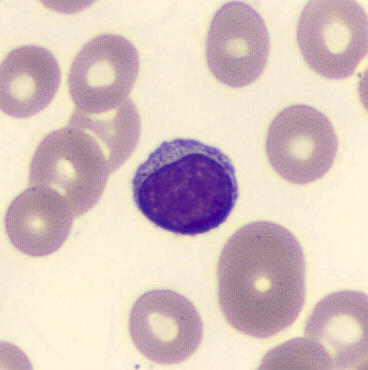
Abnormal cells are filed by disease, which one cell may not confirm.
Peripheral blood smear.
This is a lymphocyte.